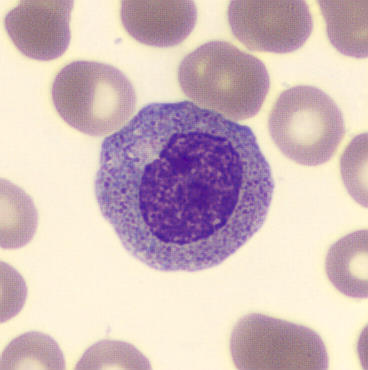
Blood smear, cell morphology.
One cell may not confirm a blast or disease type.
The cell is a promyelocyte.